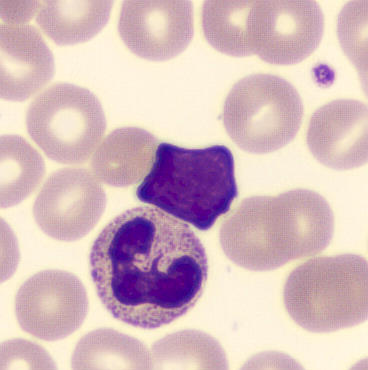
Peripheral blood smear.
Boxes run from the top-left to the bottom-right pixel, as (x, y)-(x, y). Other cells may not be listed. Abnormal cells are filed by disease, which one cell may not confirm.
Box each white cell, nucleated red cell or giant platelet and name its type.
Neutrophil: (69, 204)-(214, 330)
Follicular lymphoma cell: (136, 140)-(238, 230)